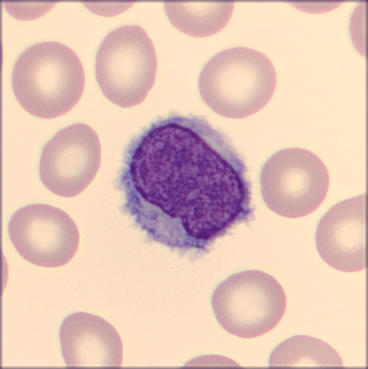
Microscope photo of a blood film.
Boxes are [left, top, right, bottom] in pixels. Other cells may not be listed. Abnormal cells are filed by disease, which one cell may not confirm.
Marginal zone lymphoma cell: [116, 113, 253, 260]